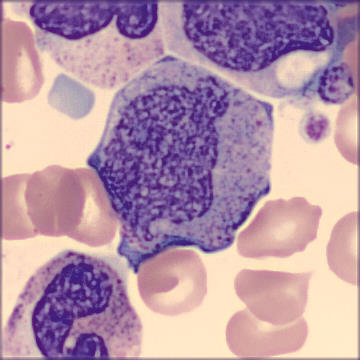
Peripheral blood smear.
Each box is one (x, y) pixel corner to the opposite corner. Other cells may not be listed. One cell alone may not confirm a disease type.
Monocyte: (87, 59) to (271, 255)